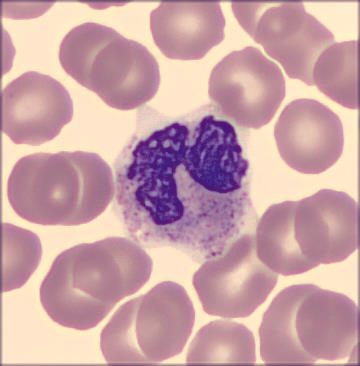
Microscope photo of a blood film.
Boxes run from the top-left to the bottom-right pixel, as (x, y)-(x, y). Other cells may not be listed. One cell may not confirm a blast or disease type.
Neutrophil: (113, 102)-(253, 260)